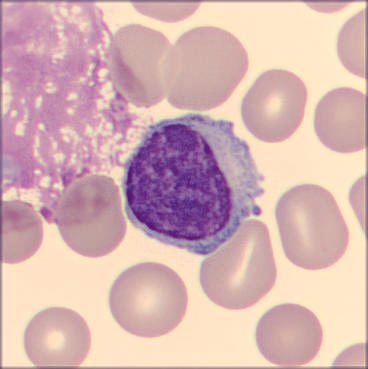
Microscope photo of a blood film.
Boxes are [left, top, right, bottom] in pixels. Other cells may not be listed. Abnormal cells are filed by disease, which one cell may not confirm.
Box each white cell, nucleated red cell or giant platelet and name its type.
Chronic lymphocytic leukemia cell: [119, 111, 263, 257]